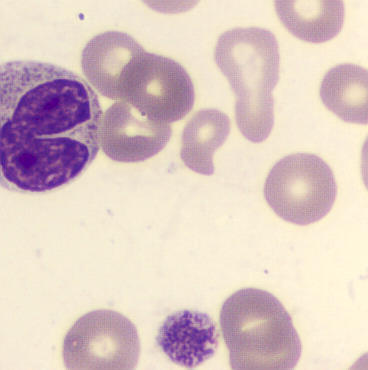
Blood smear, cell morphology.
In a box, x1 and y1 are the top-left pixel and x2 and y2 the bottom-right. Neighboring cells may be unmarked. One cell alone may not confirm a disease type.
Giant platelet: x1=131 y1=302 x2=234 y2=370